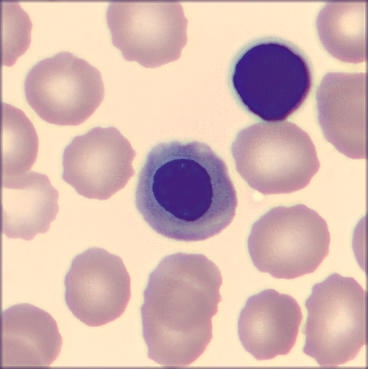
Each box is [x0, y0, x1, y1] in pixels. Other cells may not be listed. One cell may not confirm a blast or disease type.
Peripheral blood smear.
[134, 138, 237, 241]: erythroblast
[226, 27, 318, 133]: lymphocyte